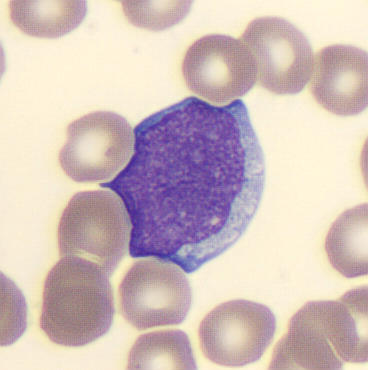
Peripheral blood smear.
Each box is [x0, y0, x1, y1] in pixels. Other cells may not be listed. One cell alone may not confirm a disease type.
Undifferentiated blast: [108, 90, 271, 277]